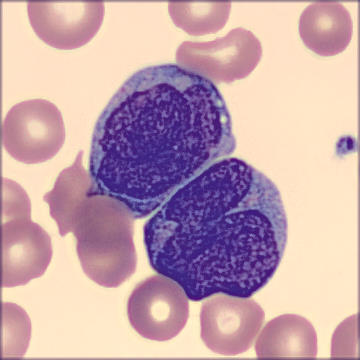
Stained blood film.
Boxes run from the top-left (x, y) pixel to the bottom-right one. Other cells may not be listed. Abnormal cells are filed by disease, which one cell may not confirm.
(87, 63) to (236, 220): acute promyelocytic leukemia (AML-M3) cell
(142, 156) to (289, 302): acute promyelocytic leukemia (AML-M3) cell